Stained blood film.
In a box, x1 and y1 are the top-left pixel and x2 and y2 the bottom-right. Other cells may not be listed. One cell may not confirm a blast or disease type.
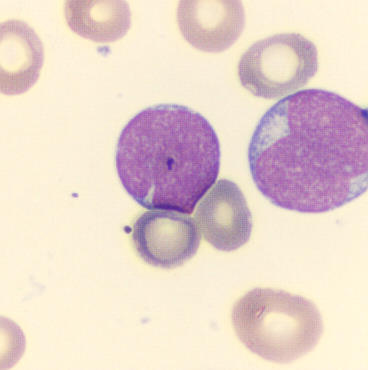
Lymphoblast: x1=114 y1=100 x2=223 y2=215
Lymphoblast: x1=245 y1=85 x2=367 y2=215